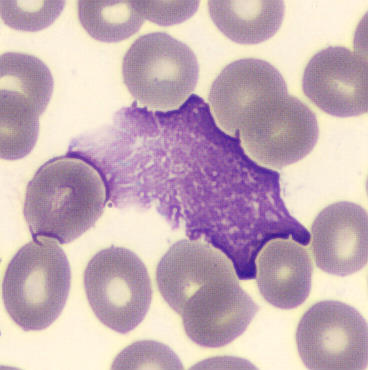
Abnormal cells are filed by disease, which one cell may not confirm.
Microscope photo of a blood film.
Cell type: lysed cell.